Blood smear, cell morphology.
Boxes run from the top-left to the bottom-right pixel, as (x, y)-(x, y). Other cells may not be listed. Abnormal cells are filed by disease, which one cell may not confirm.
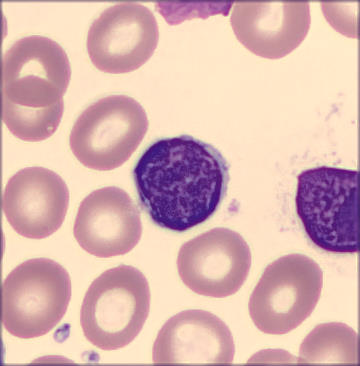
(131, 133)-(230, 232): chronic lymphocytic leukemia cell
(293, 166)-(358, 253): chronic lymphocytic leukemia cell